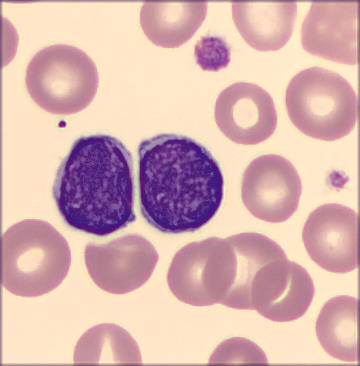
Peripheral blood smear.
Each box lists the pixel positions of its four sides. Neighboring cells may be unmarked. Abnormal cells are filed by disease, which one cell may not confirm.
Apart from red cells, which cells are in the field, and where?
Chronic lymphocytic leukemia cell: left=50, top=133, right=136, bottom=237
Chronic lymphocytic leukemia cell: left=135, top=131, right=224, bottom=235